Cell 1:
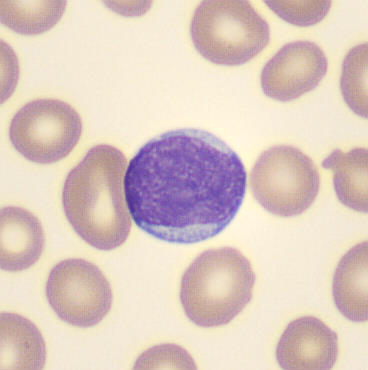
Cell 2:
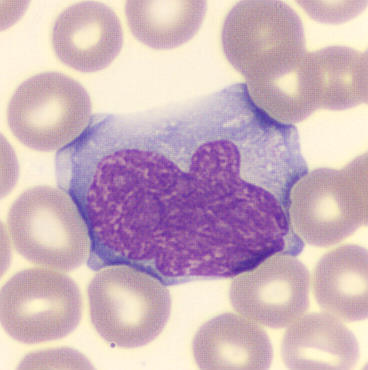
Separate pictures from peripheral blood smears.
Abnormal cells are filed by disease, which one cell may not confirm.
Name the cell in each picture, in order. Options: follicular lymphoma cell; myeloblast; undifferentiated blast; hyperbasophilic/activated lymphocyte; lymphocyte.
Cell 1: undifferentiated blast
Cell 2: hyperbasophilic/activated lymphocyte